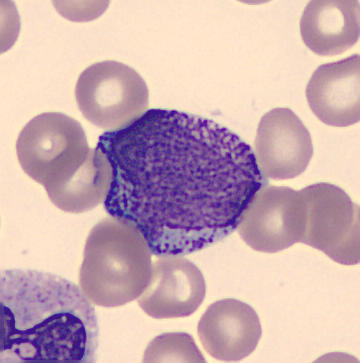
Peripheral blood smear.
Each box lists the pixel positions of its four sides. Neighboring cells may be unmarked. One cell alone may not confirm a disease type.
Promyelocyte: left=92, top=103, right=263, bottom=255